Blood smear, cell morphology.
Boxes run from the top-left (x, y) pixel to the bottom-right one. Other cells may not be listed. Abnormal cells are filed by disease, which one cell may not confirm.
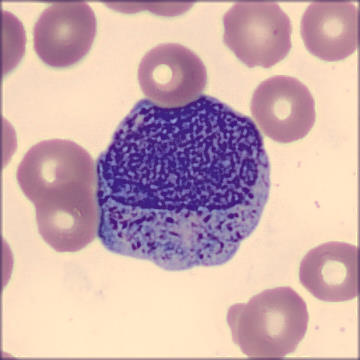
(91, 92) to (273, 272): acute promyelocytic leukemia (AML-M3) cell